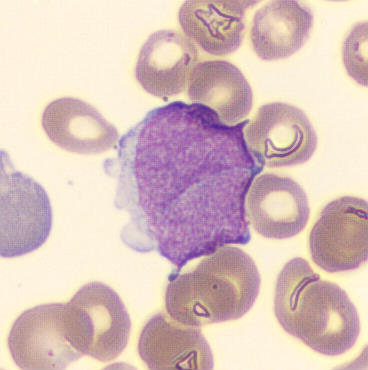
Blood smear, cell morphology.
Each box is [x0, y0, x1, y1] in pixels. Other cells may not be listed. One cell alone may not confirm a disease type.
[113, 98, 260, 268]: acute promyelocytic leukemia (AML-M3) cell